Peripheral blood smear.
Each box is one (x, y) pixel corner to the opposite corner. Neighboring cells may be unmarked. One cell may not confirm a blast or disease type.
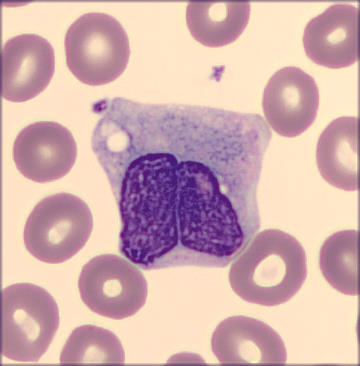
(91, 99) to (269, 271): monocyte